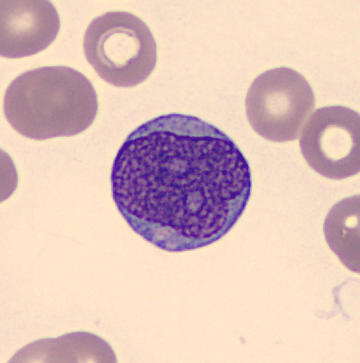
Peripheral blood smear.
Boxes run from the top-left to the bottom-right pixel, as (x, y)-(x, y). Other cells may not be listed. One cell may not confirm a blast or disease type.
(108, 111)-(254, 256): myeloblast